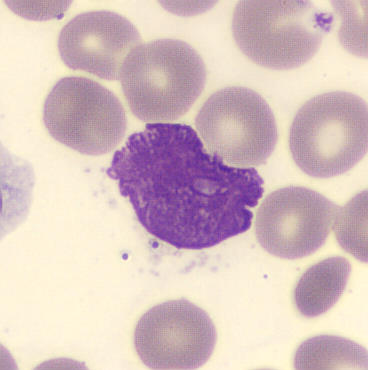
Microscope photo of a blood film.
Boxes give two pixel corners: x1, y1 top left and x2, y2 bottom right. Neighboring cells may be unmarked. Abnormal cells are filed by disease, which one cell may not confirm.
Lysed cell: x1=108 y1=121 x2=263 y2=262